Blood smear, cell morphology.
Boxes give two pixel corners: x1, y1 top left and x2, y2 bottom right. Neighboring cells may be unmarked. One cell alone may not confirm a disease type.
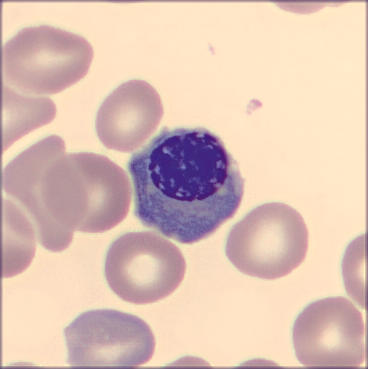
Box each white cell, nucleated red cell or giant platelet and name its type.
Erythroblast: x1=129 y1=124 x2=243 y2=243